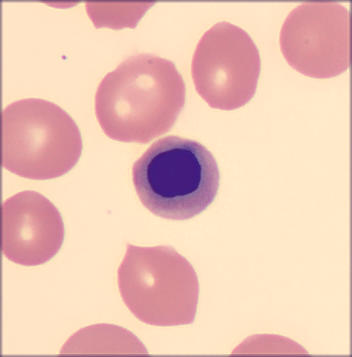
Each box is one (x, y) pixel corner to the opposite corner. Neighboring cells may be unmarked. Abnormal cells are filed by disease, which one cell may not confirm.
Microscope photo of a blood film.
Erythroblast: (132, 134) to (219, 219)